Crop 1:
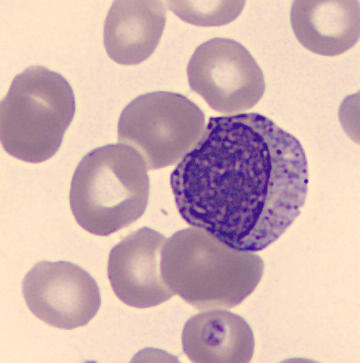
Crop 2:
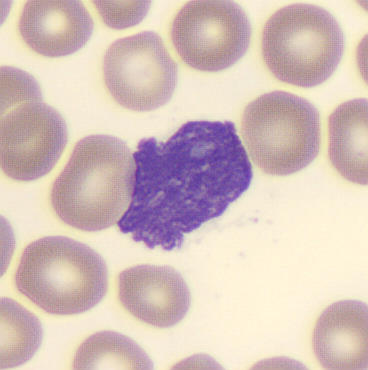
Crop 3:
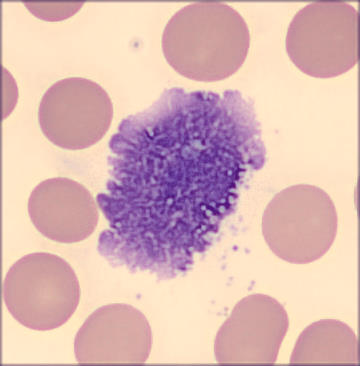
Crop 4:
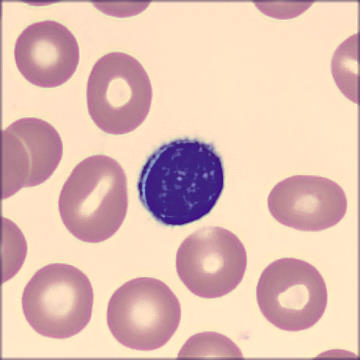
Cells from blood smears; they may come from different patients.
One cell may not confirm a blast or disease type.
Crop 1: myelocyte
Crop 2: lysed cell
Crop 3: lysed cell
Crop 4: chronic lymphocytic leukemia cell